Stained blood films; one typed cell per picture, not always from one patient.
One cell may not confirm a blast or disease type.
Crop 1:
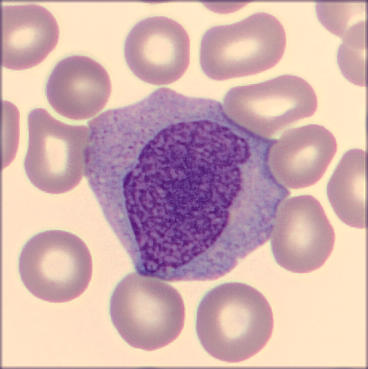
Monocyte.
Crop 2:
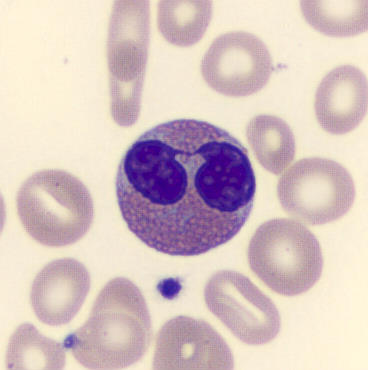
Eosinophil.